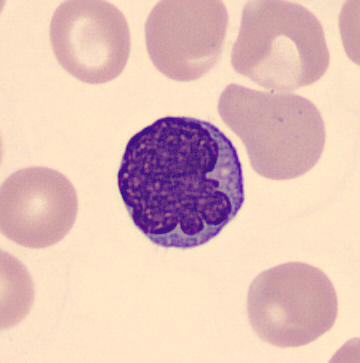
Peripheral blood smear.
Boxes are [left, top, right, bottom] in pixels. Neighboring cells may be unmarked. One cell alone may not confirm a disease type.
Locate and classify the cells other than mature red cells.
Marginal zone lymphoma cell: [114, 114, 247, 253]